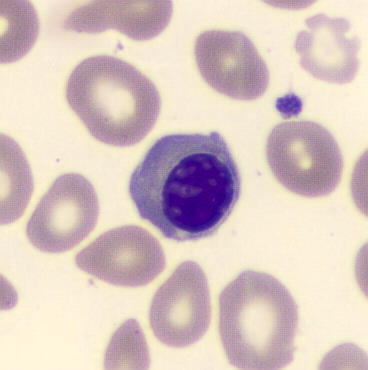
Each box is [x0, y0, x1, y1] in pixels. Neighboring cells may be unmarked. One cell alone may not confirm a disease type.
Stained blood film.
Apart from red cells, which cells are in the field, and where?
Erythroblast: [128, 129, 242, 242]